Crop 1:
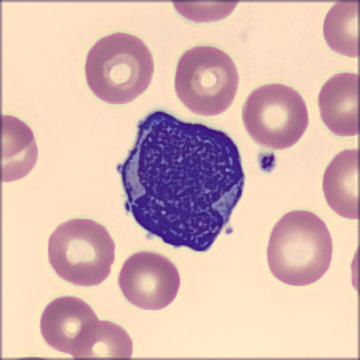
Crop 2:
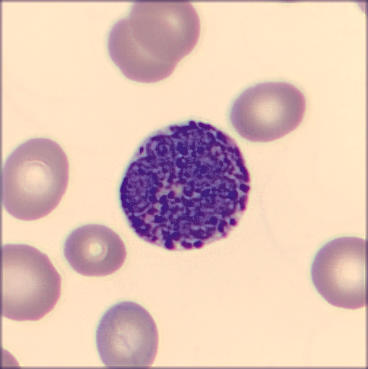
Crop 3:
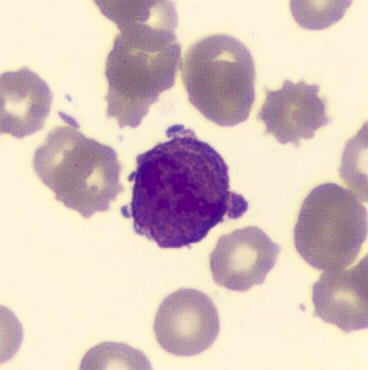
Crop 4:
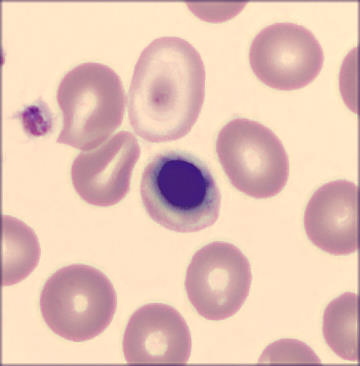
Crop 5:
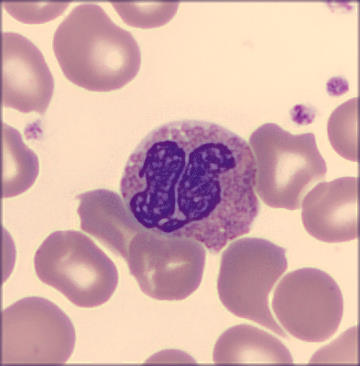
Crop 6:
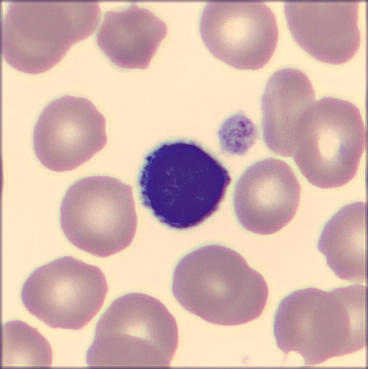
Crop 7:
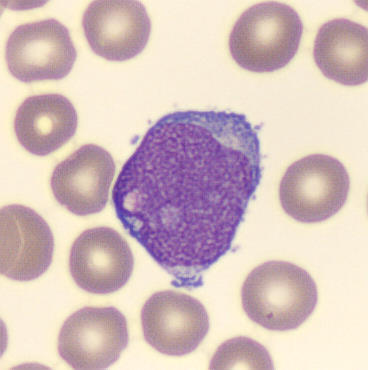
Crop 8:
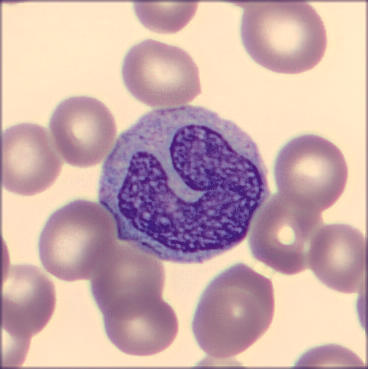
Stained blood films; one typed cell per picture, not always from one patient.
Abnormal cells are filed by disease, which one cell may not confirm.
Crop 1: acute promyelocytic leukemia (AML-M3) cell
Crop 2: basophil
Crop 3: acute promyelocytic leukemia (AML-M3) cell
Crop 4: erythroblast
Crop 5: eosinophil
Crop 6: lymphocyte
Crop 7: undifferentiated blast
Crop 8: monocyte